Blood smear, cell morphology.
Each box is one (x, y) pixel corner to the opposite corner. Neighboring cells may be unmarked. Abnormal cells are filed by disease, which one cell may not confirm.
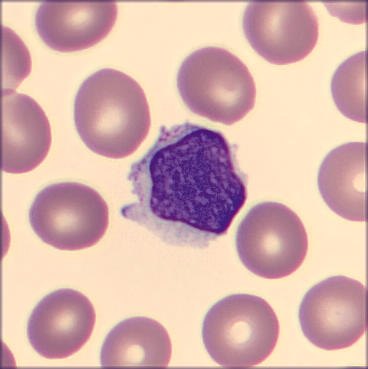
Lymphocyte: (126, 122) to (247, 248)